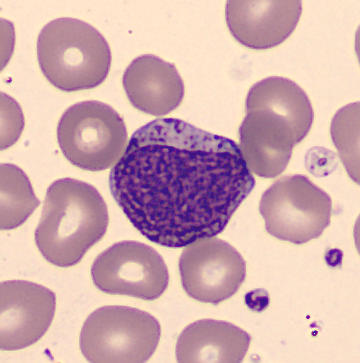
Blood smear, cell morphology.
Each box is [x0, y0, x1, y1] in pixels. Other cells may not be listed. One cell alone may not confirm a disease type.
[108, 116, 256, 249]: myelocyte